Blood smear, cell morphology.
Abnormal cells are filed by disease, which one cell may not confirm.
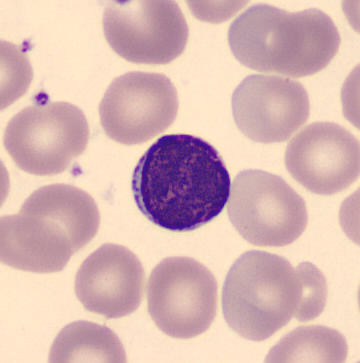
Chronic lymphocytic leukemia cell.